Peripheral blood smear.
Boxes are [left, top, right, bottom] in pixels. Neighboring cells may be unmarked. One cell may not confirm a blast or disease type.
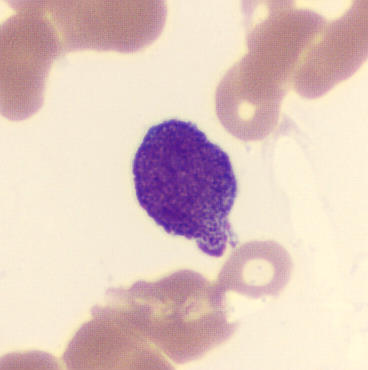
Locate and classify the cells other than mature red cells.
Acute promyelocytic leukemia (AML-M3) cell: [129, 114, 240, 249]